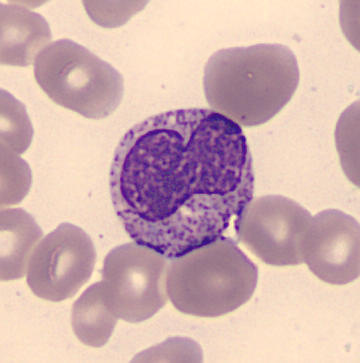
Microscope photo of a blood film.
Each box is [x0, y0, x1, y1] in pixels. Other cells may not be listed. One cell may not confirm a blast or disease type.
Metamyelocyte: [107, 105, 255, 258]